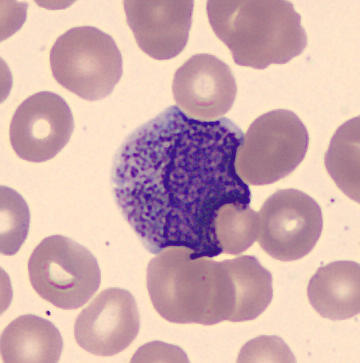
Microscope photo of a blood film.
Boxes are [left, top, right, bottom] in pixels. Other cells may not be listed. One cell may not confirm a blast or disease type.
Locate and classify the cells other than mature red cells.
Metamyelocyte: [110, 105, 252, 259]